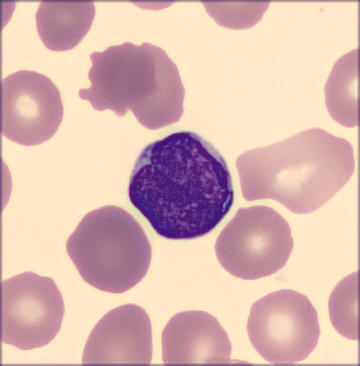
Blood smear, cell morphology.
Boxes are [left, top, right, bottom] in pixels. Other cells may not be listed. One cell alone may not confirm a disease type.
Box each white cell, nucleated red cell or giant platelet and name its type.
Follicular lymphoma cell: [126, 129, 235, 239]